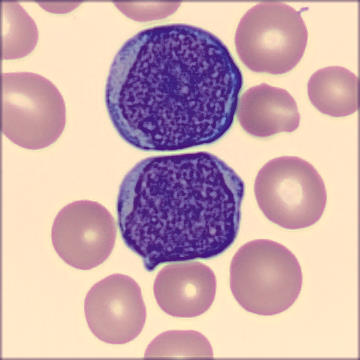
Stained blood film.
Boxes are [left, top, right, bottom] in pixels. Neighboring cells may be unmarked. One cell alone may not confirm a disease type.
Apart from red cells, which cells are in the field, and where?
Undifferentiated blast: [102, 22, 243, 154]
Undifferentiated blast: [115, 149, 245, 271]